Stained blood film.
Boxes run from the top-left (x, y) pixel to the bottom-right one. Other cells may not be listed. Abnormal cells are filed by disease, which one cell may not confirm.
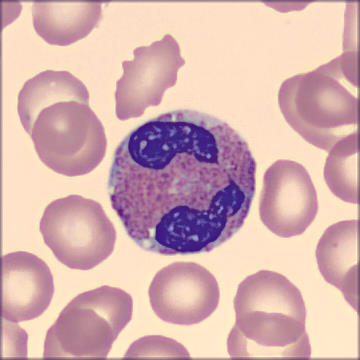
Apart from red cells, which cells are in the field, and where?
Eosinophil: (106, 107) to (259, 257)